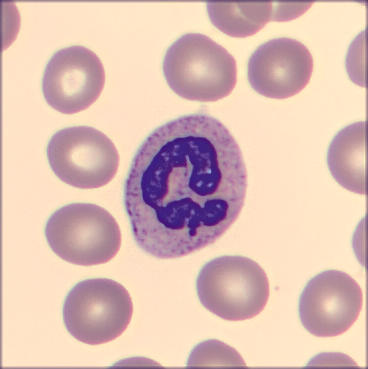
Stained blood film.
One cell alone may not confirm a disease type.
Cell type: neutrophil.